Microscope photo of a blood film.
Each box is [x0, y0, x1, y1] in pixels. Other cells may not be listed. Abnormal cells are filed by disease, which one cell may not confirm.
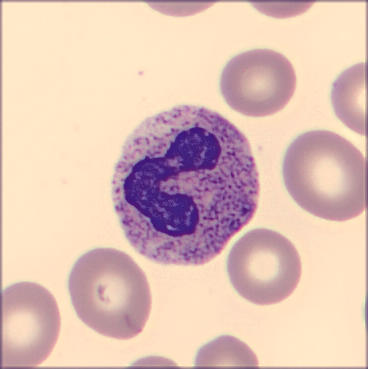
Neutrophil: [109, 104, 261, 268]